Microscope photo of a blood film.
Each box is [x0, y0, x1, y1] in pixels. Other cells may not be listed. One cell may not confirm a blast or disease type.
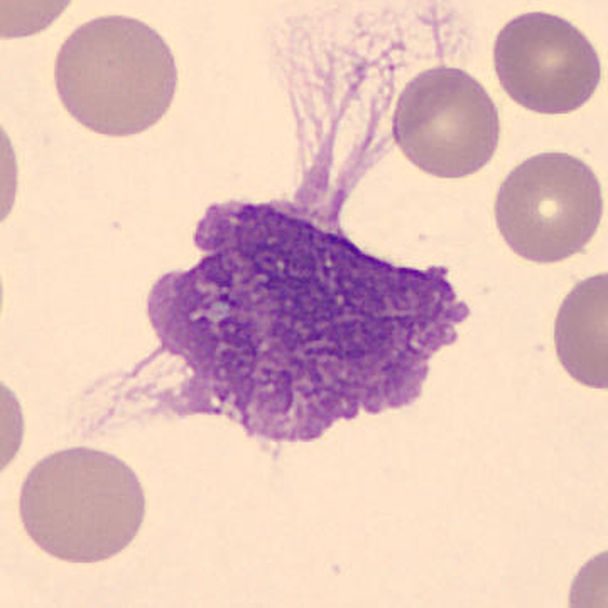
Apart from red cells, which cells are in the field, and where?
Lysed cell: [144, 195, 466, 448]